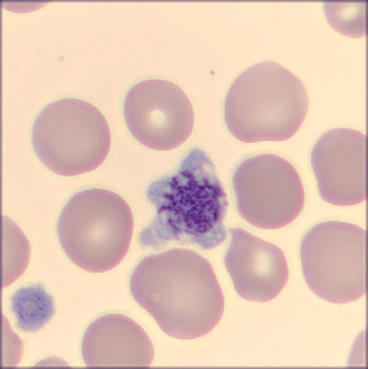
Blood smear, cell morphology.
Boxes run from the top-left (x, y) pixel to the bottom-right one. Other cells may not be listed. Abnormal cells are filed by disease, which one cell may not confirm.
Giant platelet: (138, 146) to (228, 252)